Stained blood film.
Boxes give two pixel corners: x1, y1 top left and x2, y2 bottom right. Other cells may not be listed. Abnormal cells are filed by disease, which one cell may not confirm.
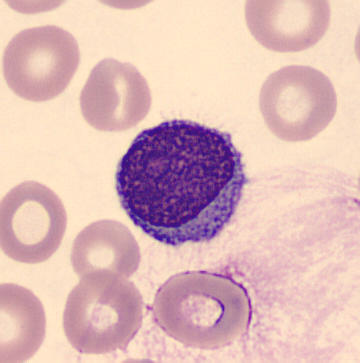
x1=114 y1=114 x2=246 y2=247: marginal zone lymphoma cell